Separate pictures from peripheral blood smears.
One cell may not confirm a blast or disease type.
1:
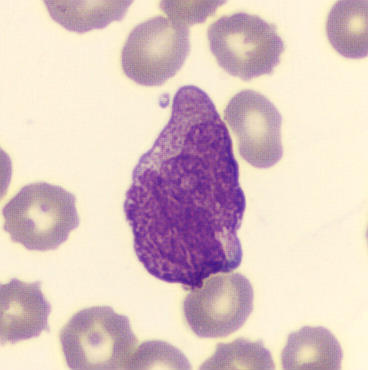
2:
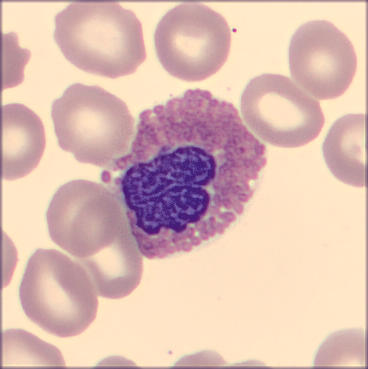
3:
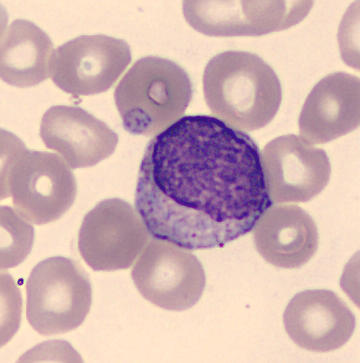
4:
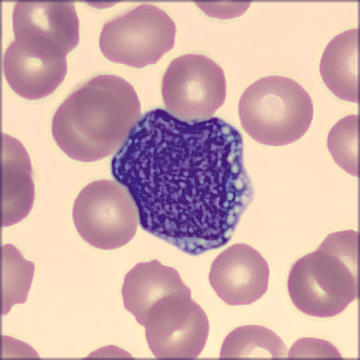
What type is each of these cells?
1: acute promyelocytic leukemia (AML-M3) cell
2: eosinophil
3: myelocyte
4: lymphoblast